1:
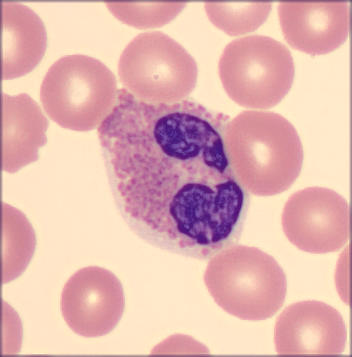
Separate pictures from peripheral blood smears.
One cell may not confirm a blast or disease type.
Eosinophil.
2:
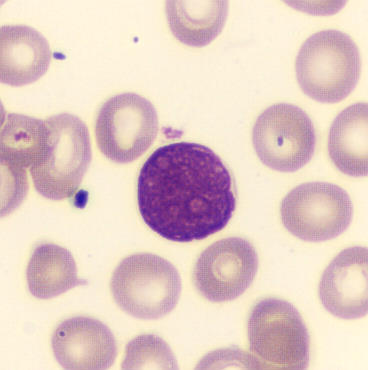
Lymphoblast.
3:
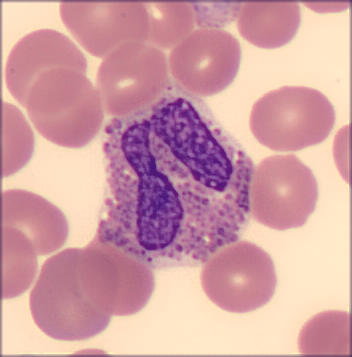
Eosinophil.